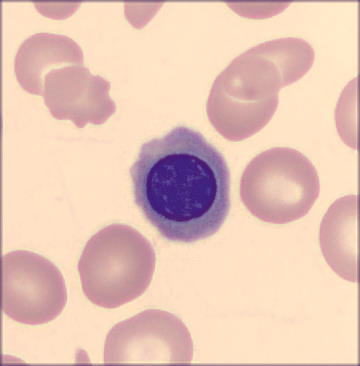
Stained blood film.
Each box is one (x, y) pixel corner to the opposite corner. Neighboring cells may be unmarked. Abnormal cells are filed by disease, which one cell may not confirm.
(131, 124) to (231, 243): erythroblast